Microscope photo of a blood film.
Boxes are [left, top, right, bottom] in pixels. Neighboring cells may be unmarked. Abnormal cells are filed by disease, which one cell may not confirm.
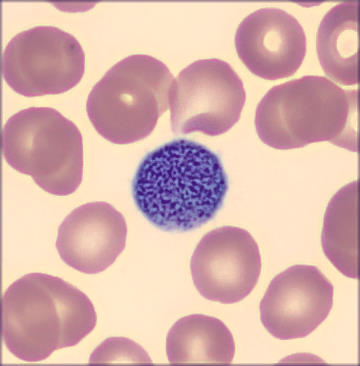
[128, 137, 232, 234]: giant platelet